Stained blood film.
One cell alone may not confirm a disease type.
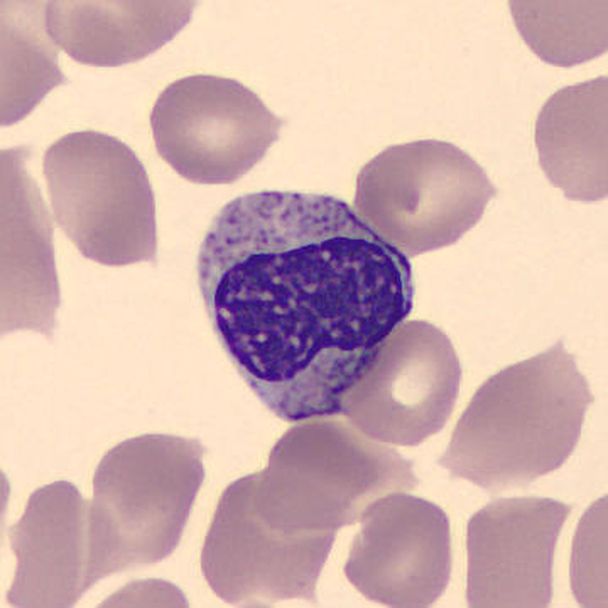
Classified as a metamyelocyte.